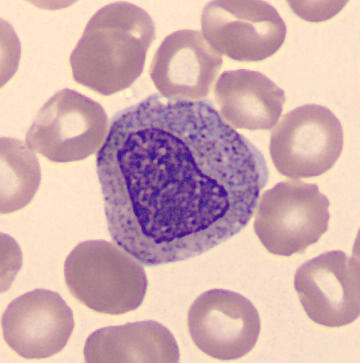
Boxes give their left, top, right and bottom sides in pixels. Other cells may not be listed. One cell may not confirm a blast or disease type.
Stained blood film.
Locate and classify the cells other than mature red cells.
Myelocyte: left=93, top=92, right=266, bottom=266